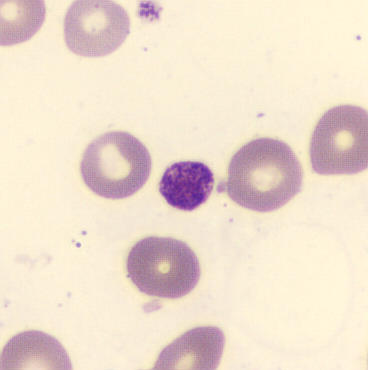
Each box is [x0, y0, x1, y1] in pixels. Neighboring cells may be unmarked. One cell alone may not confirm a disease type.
Blood smear, cell morphology.
[156, 160, 214, 212]: giant platelet